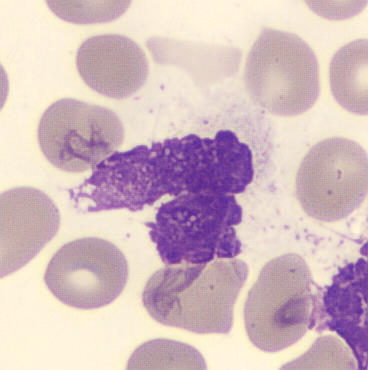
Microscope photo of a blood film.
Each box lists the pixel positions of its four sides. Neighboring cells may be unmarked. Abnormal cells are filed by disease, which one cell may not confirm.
left=78, top=108, right=269, bottom=273: lysed cell